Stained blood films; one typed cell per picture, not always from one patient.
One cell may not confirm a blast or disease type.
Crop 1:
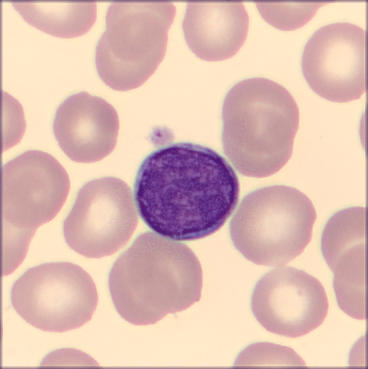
Lymphocyte.
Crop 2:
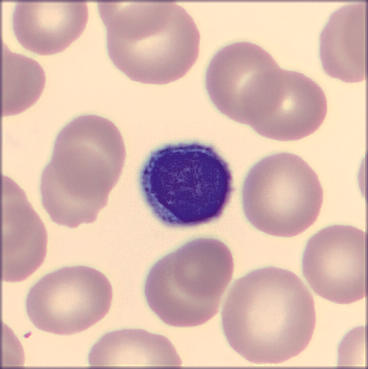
Lymphocyte.
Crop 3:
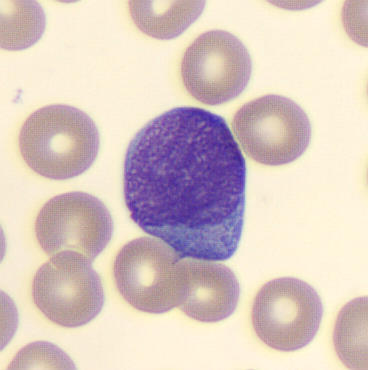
Myeloblast.
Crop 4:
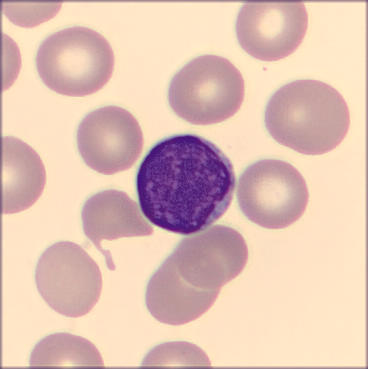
Chronic lymphocytic leukemia cell.
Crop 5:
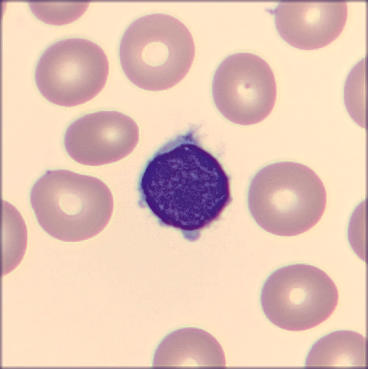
Lymphocyte.
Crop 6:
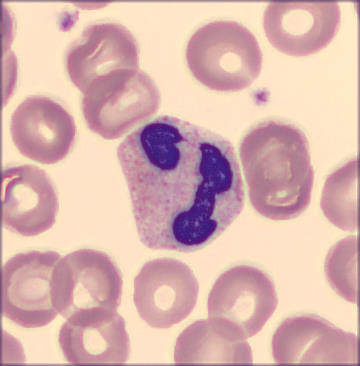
Neutrophil.